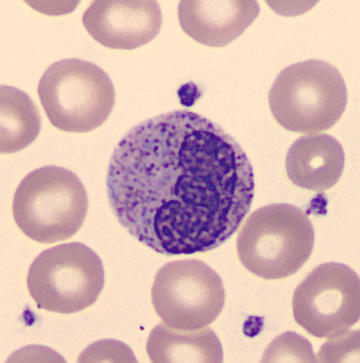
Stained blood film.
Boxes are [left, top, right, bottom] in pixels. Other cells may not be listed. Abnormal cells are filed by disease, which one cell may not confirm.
Metamyelocyte: [102, 109, 254, 257]